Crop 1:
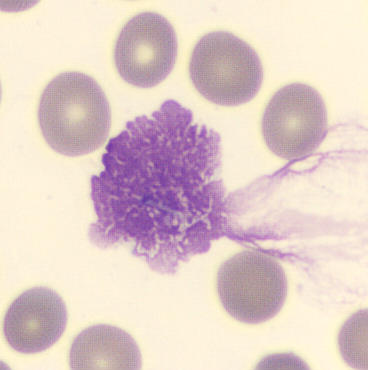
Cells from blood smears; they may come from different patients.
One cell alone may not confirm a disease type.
Lysed cell.
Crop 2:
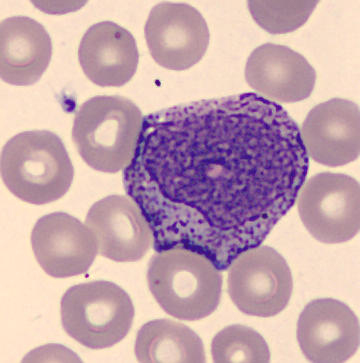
Promyelocyte.
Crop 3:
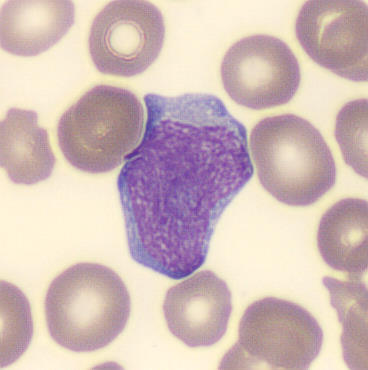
Undifferentiated blast.